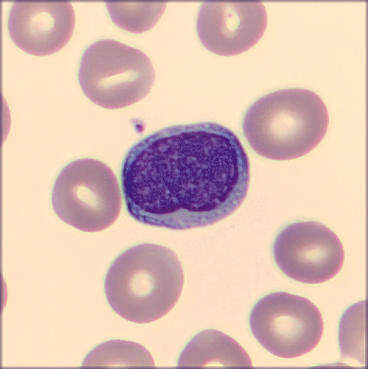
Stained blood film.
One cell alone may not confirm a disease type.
Lymphocyte.